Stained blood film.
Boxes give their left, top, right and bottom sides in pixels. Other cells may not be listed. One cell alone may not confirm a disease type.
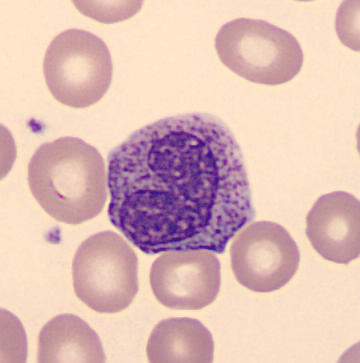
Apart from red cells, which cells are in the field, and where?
Metamyelocyte: left=103, top=111, right=255, bottom=257